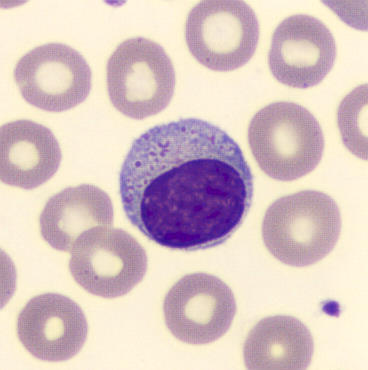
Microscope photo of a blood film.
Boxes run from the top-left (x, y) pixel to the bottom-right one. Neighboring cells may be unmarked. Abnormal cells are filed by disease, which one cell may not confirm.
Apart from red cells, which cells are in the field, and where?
Large granular lymphocyte: (117, 115) to (256, 253)